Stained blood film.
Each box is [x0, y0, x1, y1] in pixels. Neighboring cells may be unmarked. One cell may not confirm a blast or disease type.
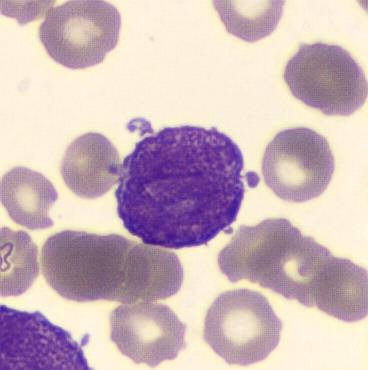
[114, 121, 247, 250]: acute promyelocytic leukemia (AML-M3) cell